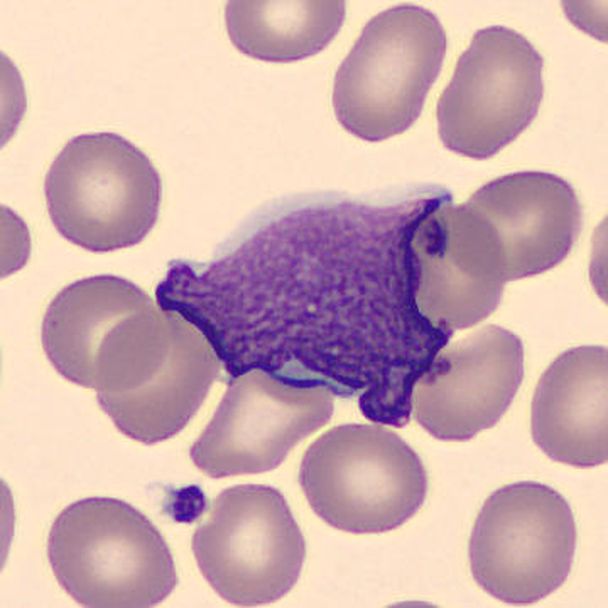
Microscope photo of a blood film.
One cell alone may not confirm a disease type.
Myeloblast.